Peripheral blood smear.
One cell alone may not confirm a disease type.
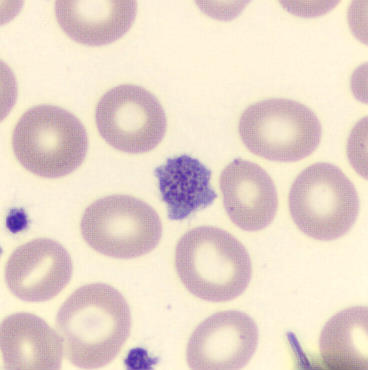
Giant platelet.